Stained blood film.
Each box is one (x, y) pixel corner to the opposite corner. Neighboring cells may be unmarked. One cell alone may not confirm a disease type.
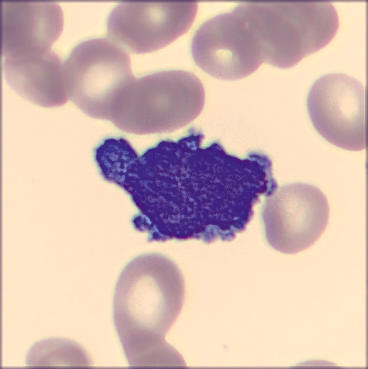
Acute promyelocytic leukemia (AML-M3) cell: (92, 127) to (273, 246)